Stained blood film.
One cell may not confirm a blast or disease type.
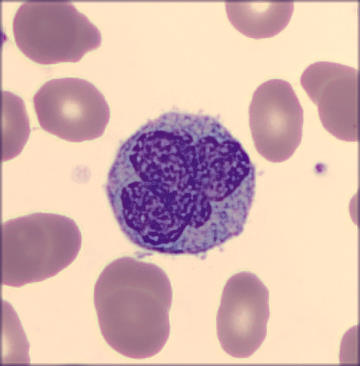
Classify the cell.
This is a monocyte.